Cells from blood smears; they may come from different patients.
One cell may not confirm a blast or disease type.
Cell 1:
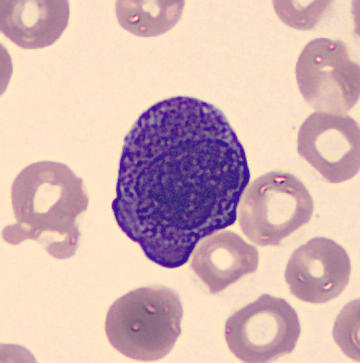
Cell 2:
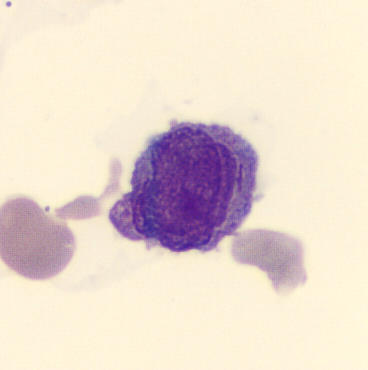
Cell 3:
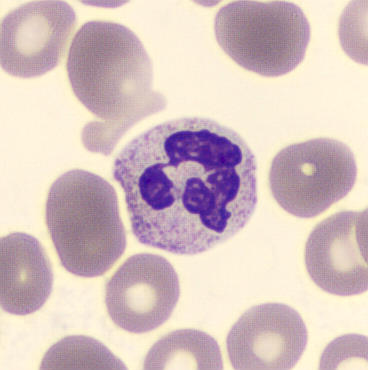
Cell 1: acute promyelocytic leukemia (AML-M3) cell
Cell 2: acute promyelocytic leukemia (AML-M3) cell
Cell 3: neutrophil